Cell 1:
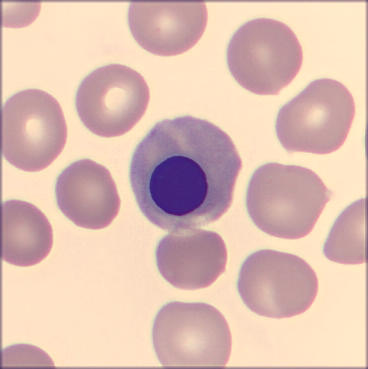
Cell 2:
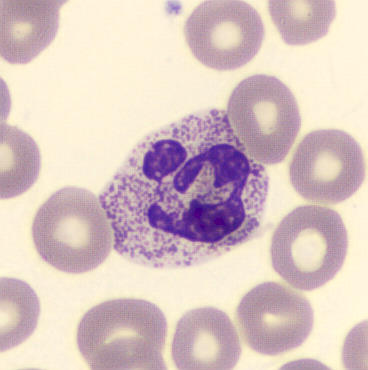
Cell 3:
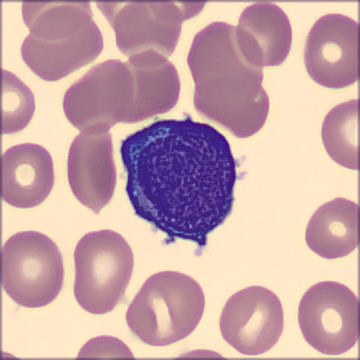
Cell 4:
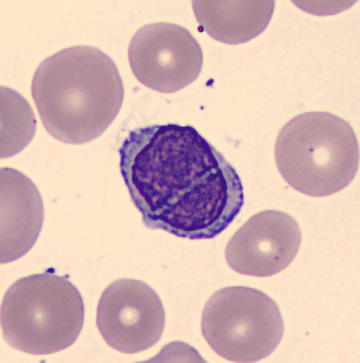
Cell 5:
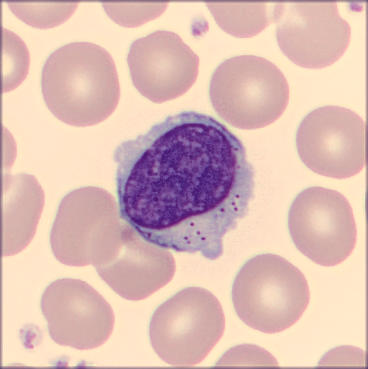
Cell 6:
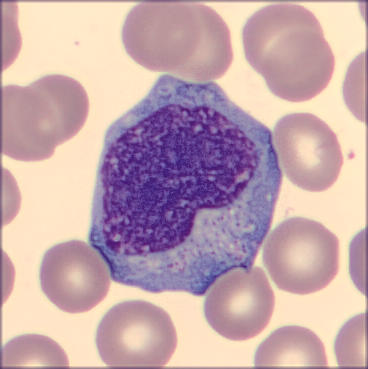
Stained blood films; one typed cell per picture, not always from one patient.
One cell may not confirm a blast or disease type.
Cell 1: erythroblast
Cell 2: neutrophil
Cell 3: acute promyelocytic leukemia (AML-M3) cell
Cell 4: chronic lymphocytic leukemia cell
Cell 5: large granular lymphocyte
Cell 6: hyperbasophilic/activated lymphocyte